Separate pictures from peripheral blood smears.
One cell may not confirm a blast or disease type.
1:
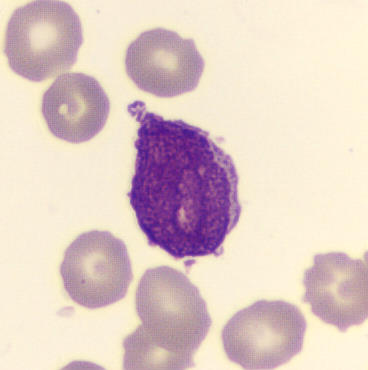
Acute promyelocytic leukemia (AML-M3) cell.
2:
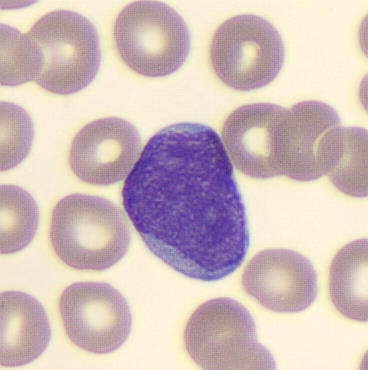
Myeloblast.
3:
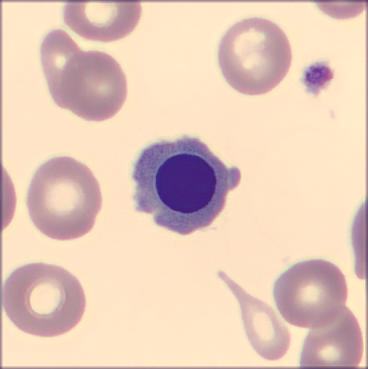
Erythroblast.